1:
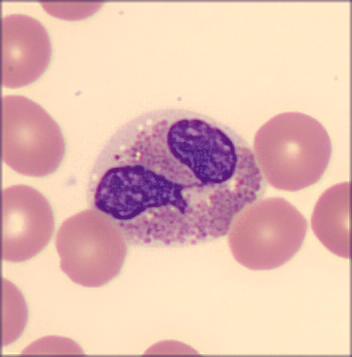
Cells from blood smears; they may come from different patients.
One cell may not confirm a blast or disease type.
Eosinophil.
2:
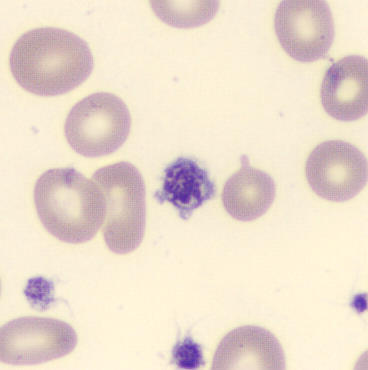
Giant platelet.
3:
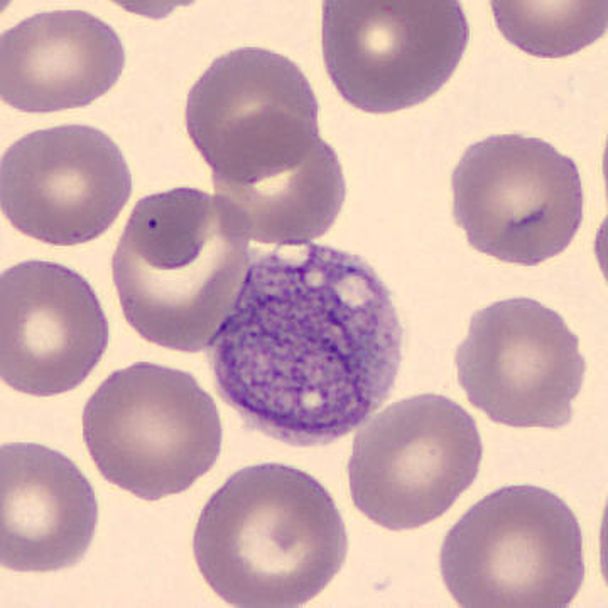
Giant platelet.